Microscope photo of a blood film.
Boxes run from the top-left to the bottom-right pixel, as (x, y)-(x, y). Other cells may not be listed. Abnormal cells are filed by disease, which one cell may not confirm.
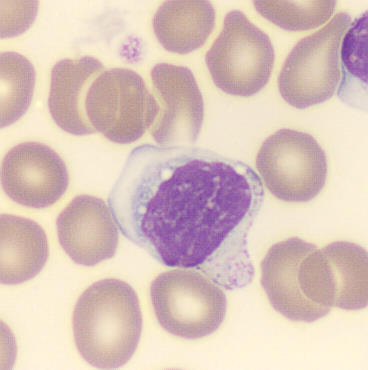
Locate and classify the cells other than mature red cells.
Large granular lymphocyte: (108, 141)-(265, 291)
Large granular lymphocyte: (334, 1)-(368, 114)